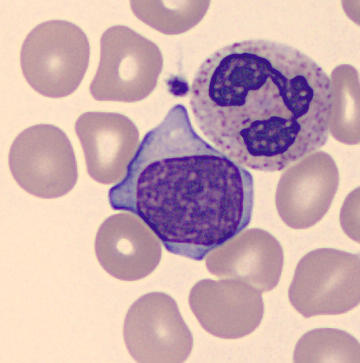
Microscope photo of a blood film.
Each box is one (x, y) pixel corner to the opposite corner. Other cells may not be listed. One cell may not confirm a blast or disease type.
(98, 106) to (241, 260): large granular lymphocyte